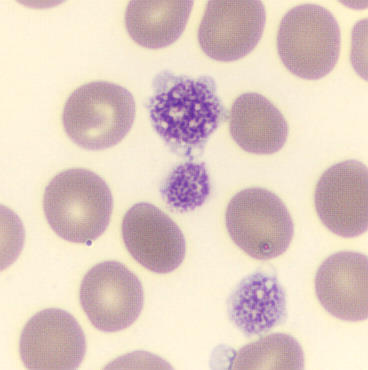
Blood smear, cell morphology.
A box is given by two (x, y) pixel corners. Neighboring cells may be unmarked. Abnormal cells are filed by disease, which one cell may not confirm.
(147, 70)-(223, 159): giant platelet